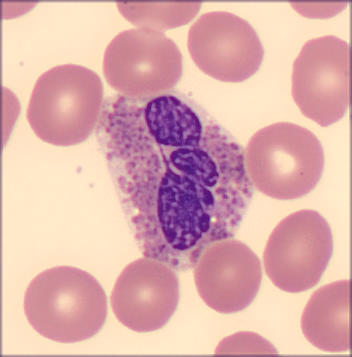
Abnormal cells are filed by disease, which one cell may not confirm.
Peripheral blood smear.
Classified as an eosinophil.